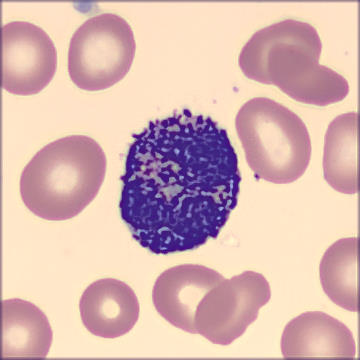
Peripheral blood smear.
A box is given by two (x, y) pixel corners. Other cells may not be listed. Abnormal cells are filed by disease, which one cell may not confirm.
Basophil: (117, 107)-(244, 256)